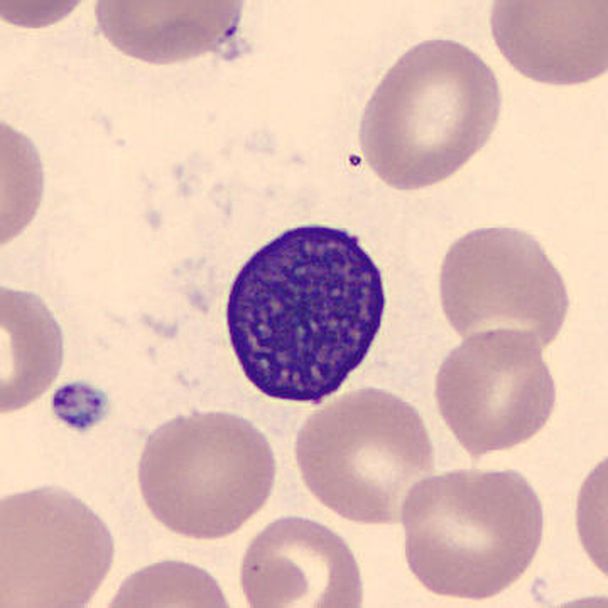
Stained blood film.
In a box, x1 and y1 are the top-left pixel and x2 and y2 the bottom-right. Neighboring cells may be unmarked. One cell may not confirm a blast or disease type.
x1=223 y1=221 x2=388 y2=406: lysed cell